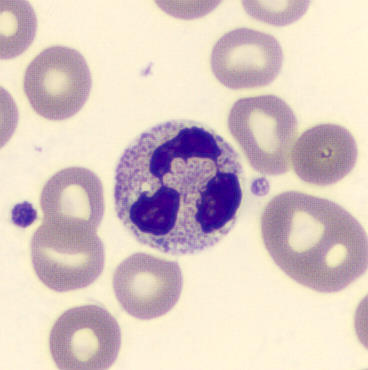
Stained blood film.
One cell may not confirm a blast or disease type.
This is a neutrophil.